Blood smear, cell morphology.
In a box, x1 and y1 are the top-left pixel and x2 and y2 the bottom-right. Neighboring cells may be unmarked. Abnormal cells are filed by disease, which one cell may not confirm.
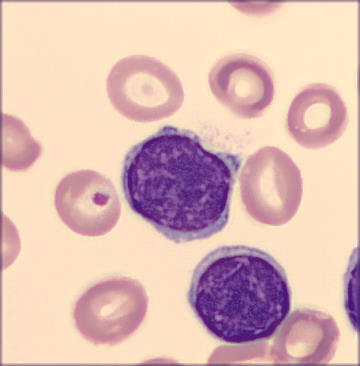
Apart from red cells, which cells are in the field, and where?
3 cells are marked: chronic lymphocytic leukemia cell (3).
Chronic lymphocytic leukemia cell: x1=120 y1=123 x2=238 y2=244
Chronic lymphocytic leukemia cell: x1=187 y1=243 x2=291 y2=346
Chronic lymphocytic leukemia cell: x1=340 y1=230 x2=359 y2=347